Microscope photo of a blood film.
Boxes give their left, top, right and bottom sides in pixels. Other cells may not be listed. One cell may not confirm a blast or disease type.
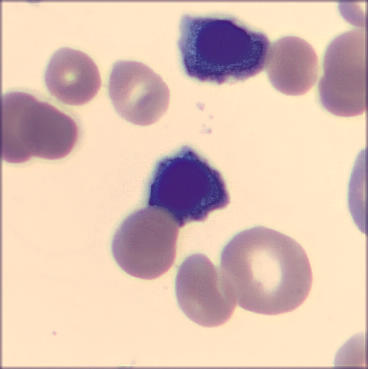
Erythroblast: left=140, top=144, right=230, bottom=225
Erythroblast: left=175, top=8, right=269, bottom=86